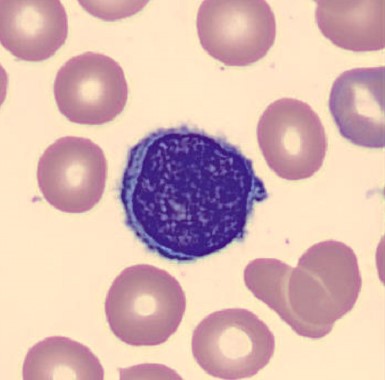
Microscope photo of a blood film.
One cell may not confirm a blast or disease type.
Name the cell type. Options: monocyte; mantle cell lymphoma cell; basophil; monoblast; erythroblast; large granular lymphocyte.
The cell is a mantle cell lymphoma cell.